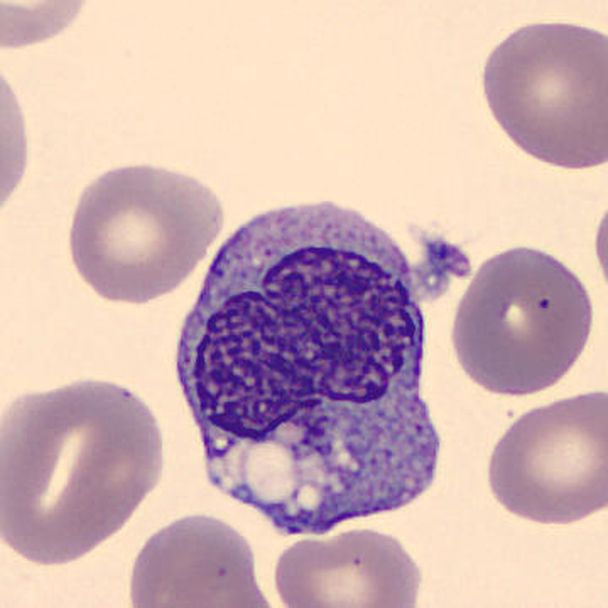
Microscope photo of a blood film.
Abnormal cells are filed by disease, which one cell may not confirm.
Cell type: monocyte.